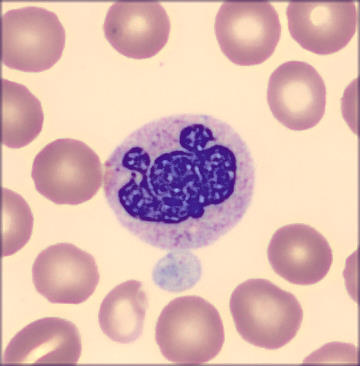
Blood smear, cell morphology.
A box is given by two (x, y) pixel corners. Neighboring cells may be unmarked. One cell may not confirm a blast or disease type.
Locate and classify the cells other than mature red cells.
Neutrophil: (101, 109)-(256, 252)